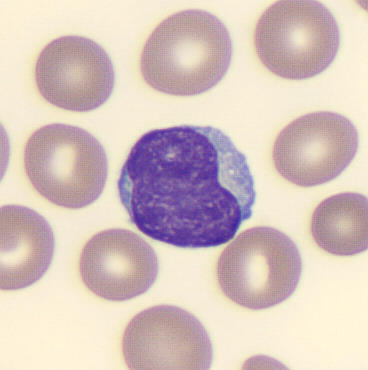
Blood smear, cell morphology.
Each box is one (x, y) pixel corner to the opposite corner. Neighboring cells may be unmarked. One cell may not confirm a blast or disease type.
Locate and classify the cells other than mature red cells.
Chronic lymphocytic leukemia cell: (115, 122) to (258, 251)